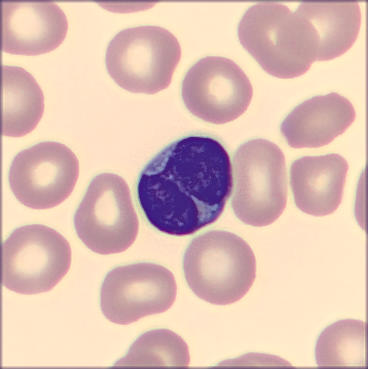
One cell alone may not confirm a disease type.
Microscope photo of a blood film.
Chronic lymphocytic leukemia cell.